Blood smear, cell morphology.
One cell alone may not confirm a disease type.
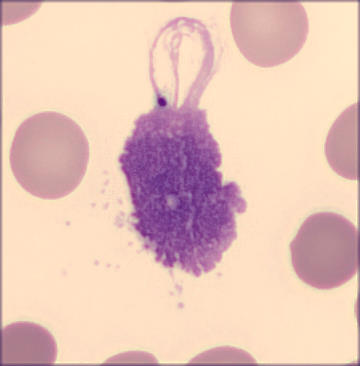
Lysed cell.